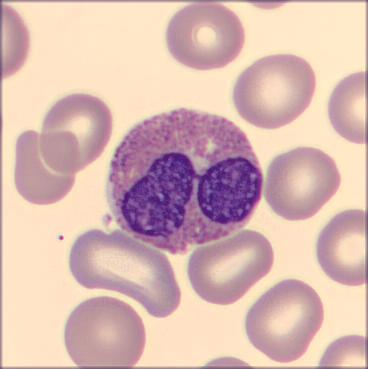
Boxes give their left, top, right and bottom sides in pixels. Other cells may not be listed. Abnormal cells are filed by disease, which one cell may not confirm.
Blood smear, cell morphology.
Eosinophil: left=103, top=103, right=263, bottom=255